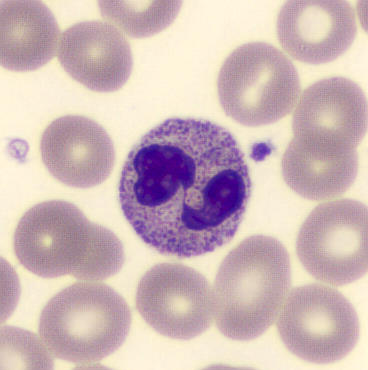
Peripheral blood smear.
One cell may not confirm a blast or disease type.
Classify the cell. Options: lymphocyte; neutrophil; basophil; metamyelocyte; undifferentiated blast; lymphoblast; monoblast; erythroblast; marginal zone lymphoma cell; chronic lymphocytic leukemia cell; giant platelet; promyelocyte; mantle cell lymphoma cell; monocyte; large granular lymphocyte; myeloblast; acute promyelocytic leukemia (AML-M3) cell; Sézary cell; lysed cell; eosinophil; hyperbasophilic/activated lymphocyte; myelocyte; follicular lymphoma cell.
Neutrophil.